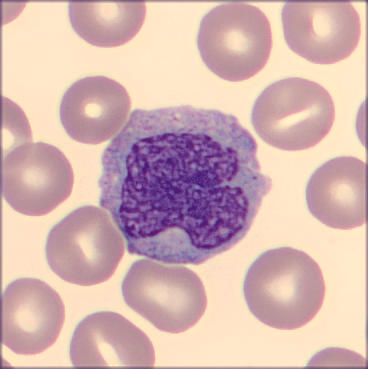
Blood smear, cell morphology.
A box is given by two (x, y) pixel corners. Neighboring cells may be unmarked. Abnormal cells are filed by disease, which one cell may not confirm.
Monocyte: (97, 101)-(266, 267)